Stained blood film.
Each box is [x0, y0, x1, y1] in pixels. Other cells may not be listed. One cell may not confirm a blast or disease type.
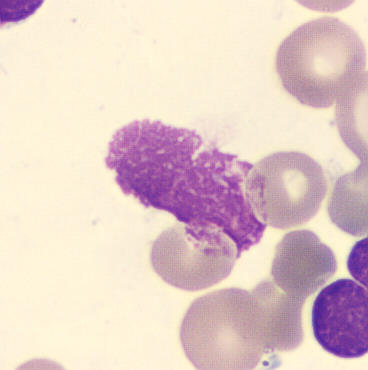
Lysed cell: [104, 117, 265, 265]